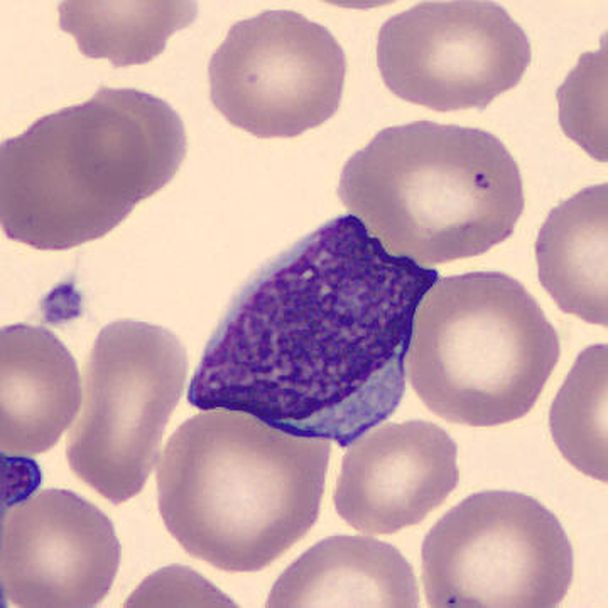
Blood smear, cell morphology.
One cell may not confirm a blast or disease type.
Myeloblast.